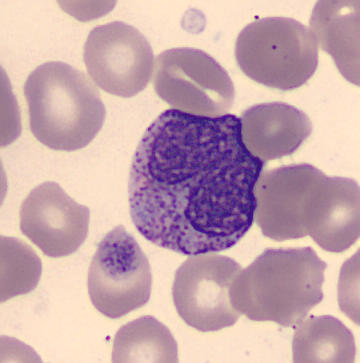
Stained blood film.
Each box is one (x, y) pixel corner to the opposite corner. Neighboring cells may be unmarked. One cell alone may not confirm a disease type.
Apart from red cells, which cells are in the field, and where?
Metamyelocyte: (126, 106) to (263, 257)